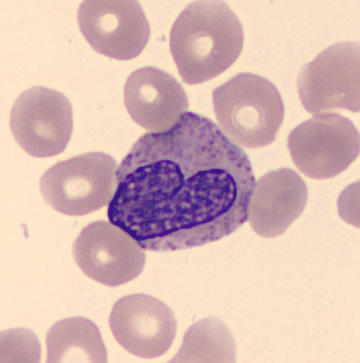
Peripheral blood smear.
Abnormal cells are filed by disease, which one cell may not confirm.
The cell is a metamyelocyte.